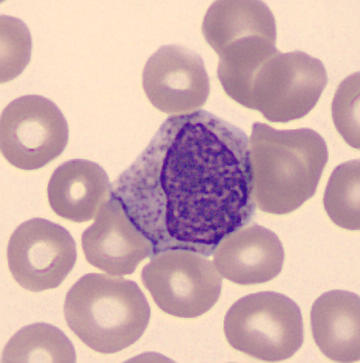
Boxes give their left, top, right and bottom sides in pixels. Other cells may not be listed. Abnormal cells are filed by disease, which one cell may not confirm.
Microscope photo of a blood film.
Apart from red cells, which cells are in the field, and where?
Myelocyte: left=112, top=108, right=257, bottom=258